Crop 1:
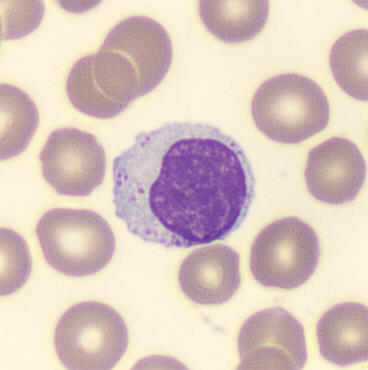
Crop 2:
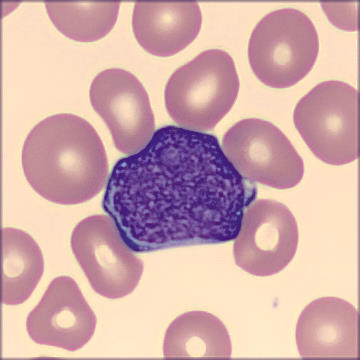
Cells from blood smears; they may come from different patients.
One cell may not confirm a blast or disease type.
Crop 1: large granular lymphocyte
Crop 2: undifferentiated blast